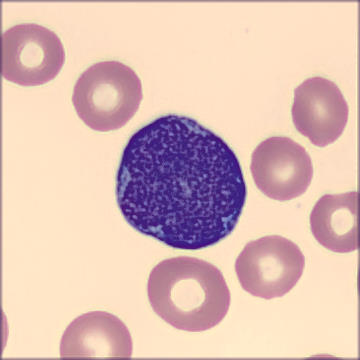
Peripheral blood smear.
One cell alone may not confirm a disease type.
Acute promyelocytic leukemia (AML-M3) cell.